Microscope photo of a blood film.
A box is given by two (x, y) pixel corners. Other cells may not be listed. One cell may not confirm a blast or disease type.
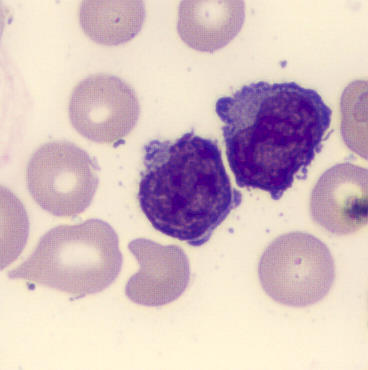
Lymphoblast: (134, 130)-(238, 247)
Lymphoblast: (215, 77)-(333, 198)